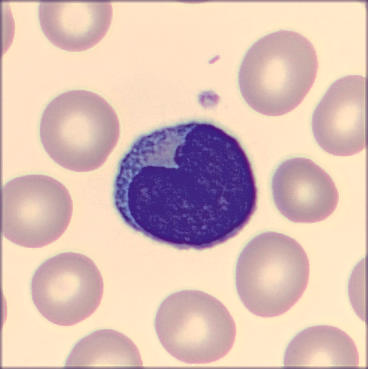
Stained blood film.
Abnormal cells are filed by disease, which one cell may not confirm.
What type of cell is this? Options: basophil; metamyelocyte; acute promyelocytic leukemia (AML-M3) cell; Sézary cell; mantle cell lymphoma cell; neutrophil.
This is a Sézary cell.